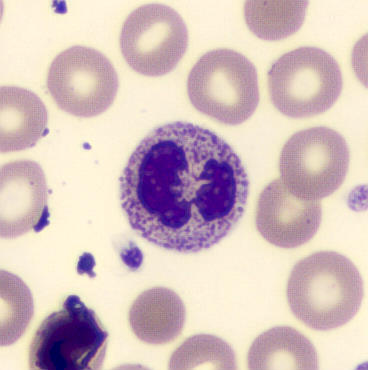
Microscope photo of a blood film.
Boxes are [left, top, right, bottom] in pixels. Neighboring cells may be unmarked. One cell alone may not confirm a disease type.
Neutrophil: [116, 119, 253, 256]